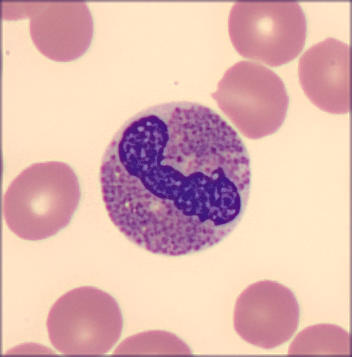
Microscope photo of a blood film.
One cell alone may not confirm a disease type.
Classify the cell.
The cell is an eosinophil.